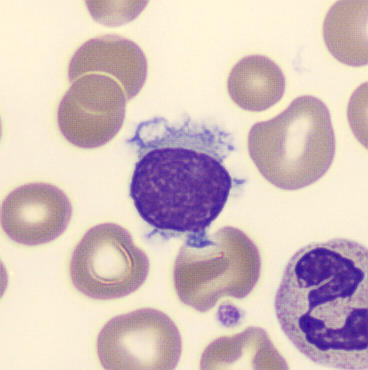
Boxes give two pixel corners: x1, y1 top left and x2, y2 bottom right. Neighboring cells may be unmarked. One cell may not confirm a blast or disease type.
Stained blood film.
Neutrophil: x1=273 y1=235 x2=368 y2=369